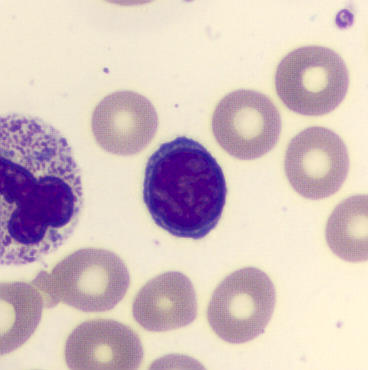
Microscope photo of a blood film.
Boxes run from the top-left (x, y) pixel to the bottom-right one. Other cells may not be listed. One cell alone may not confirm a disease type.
Lymphocyte: (140, 135) to (230, 241)